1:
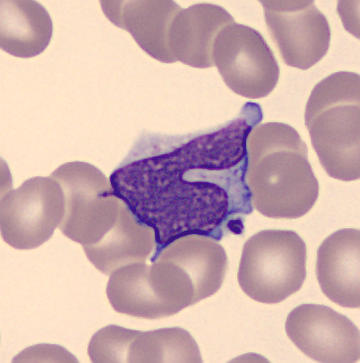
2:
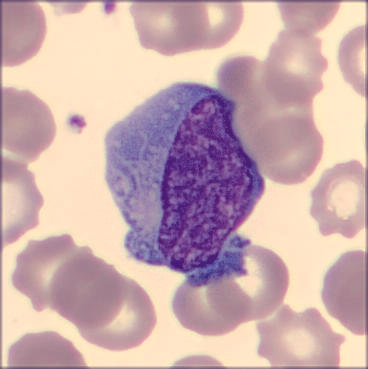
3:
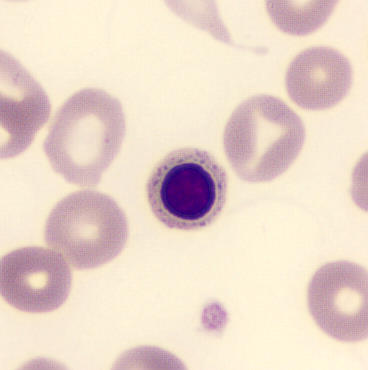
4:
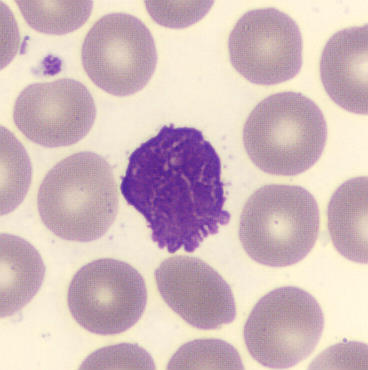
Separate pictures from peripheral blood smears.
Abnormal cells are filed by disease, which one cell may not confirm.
1: hyperbasophilic/activated lymphocyte
2: hyperbasophilic/activated lymphocyte
3: erythroblast
4: lysed cell